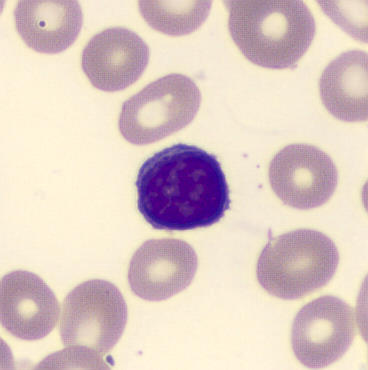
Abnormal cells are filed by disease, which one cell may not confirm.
Microscope photo of a blood film.
This is a lymphocyte.